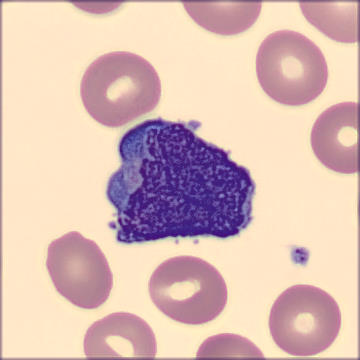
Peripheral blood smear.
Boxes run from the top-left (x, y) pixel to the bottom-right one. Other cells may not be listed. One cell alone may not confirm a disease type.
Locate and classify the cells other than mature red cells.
Acute promyelocytic leukemia (AML-M3) cell: (103, 116) to (256, 247)